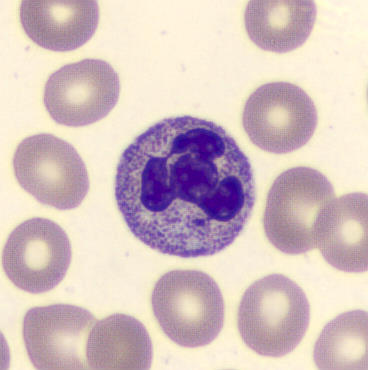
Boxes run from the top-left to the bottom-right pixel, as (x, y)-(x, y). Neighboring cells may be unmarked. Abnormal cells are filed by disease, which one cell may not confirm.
Blood smear, cell morphology.
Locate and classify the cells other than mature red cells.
Neutrophil: (111, 111)-(260, 261)